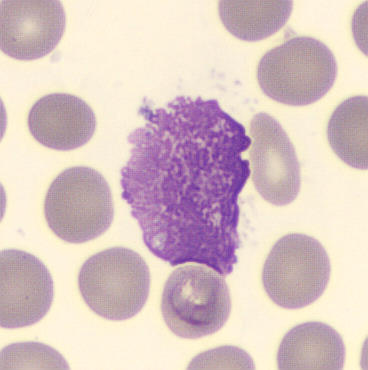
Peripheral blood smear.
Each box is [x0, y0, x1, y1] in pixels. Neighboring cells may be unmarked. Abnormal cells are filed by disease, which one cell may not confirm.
[116, 94, 255, 280]: lysed cell